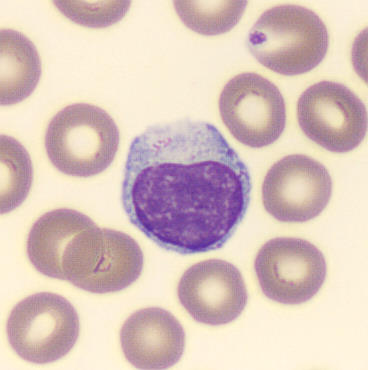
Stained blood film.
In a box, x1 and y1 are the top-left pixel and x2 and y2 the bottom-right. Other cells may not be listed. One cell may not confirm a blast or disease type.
x1=119 y1=117 x2=255 y2=259: large granular lymphocyte